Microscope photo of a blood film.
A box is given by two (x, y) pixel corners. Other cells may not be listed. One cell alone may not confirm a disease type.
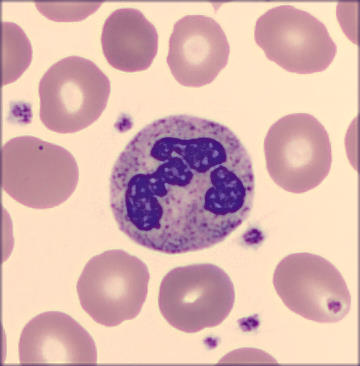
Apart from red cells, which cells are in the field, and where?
Neutrophil: (107, 113)-(256, 257)